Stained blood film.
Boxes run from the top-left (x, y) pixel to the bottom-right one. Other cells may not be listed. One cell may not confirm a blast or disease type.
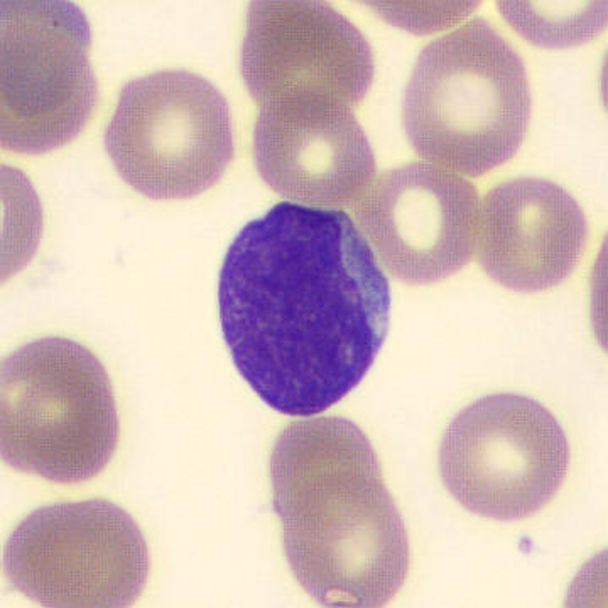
Undifferentiated blast: (215, 195) to (399, 418)